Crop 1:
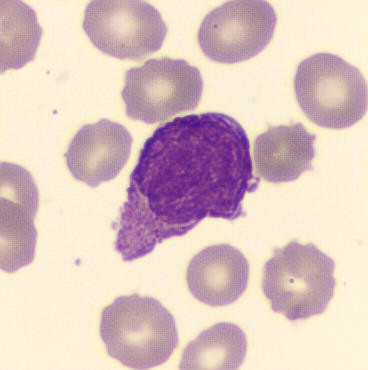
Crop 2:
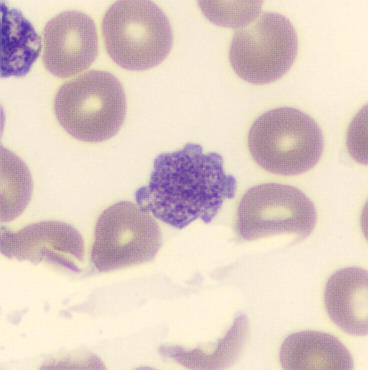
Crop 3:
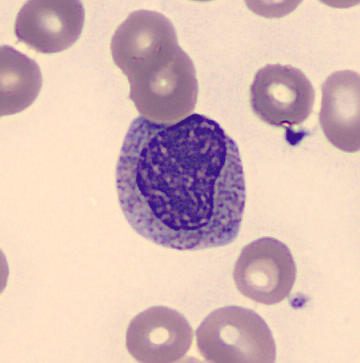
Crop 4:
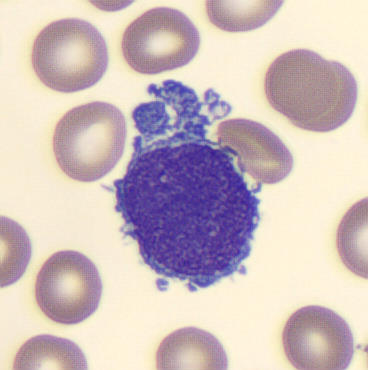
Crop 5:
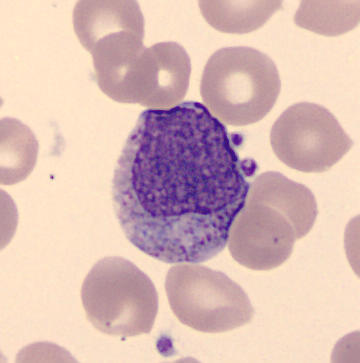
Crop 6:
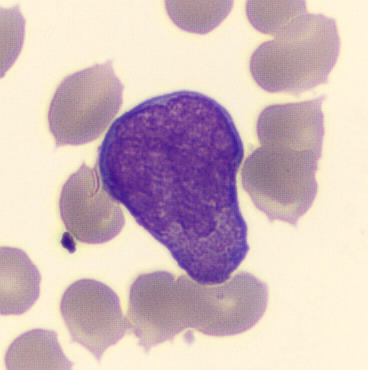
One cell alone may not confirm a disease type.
Cells from blood smears; they may come from different patients.
Crop 1: acute promyelocytic leukemia (AML-M3) cell
Crop 2: giant platelet
Crop 3: myelocyte
Crop 4: undifferentiated blast
Crop 5: myelocyte
Crop 6: acute promyelocytic leukemia (AML-M3) cell